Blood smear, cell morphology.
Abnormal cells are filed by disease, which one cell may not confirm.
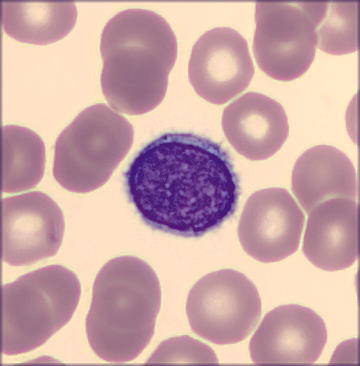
Lymphocyte.